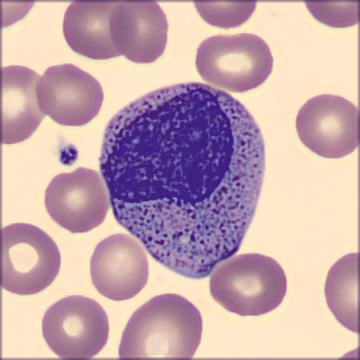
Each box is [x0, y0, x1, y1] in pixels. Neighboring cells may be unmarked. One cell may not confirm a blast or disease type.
Peripheral blood smear.
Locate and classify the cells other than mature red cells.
Acute promyelocytic leukemia (AML-M3) cell: [97, 77, 268, 280]